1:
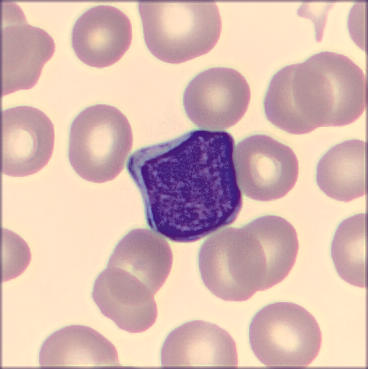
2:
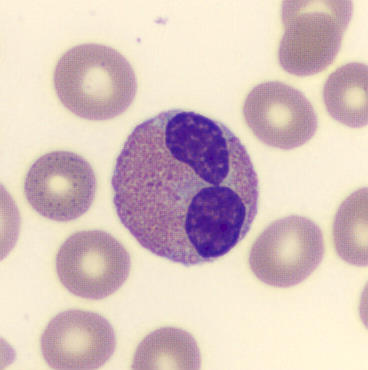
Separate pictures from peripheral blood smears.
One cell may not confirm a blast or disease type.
1: chronic lymphocytic leukemia cell
2: eosinophil